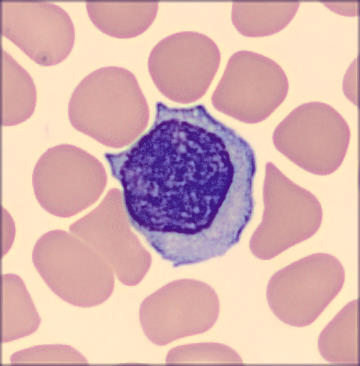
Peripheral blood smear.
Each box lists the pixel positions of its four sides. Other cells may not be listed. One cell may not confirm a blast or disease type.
Marginal zone lymphoma cell: left=115, top=102, right=257, bottom=266